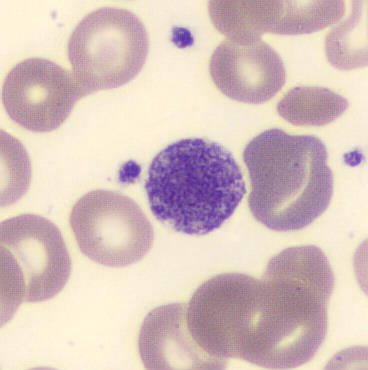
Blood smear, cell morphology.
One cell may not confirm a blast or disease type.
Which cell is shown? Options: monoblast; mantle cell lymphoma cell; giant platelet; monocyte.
Giant platelet.